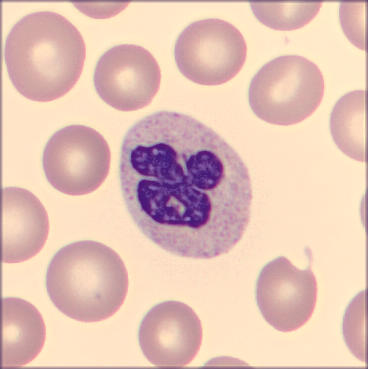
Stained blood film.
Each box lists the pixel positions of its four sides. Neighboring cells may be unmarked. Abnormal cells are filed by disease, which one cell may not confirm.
Neutrophil: left=117, top=108, right=253, bottom=259